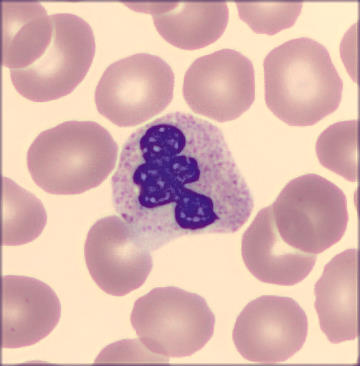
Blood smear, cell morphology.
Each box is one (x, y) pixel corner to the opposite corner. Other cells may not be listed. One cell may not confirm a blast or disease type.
Neutrophil: (110, 108) to (252, 249)